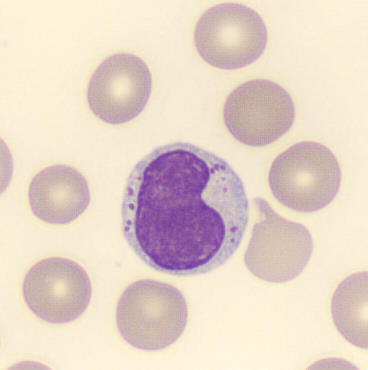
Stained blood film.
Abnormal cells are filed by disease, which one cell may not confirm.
Classified as a large granular lymphocyte.